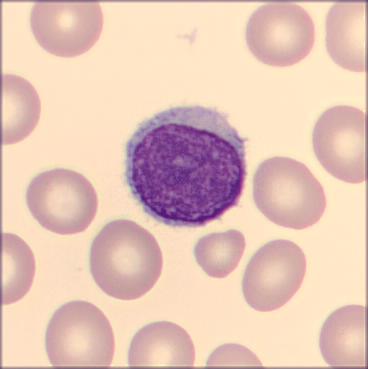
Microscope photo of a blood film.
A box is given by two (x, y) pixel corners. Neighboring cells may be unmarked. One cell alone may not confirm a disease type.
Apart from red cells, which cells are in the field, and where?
Marginal zone lymphoma cell: (122, 103)-(249, 230)